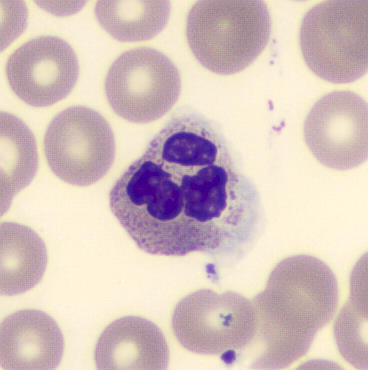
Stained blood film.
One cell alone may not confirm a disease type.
The cell is a neutrophil.